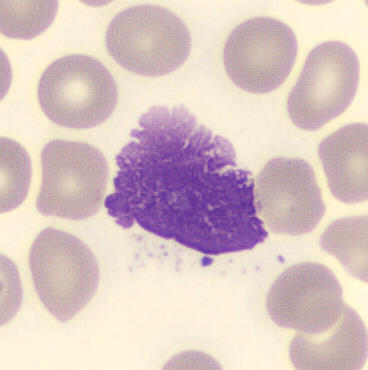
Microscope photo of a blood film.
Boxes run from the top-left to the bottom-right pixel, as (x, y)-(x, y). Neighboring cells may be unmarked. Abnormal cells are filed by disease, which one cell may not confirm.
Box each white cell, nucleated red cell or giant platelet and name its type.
Lysed cell: (102, 105)-(266, 278)